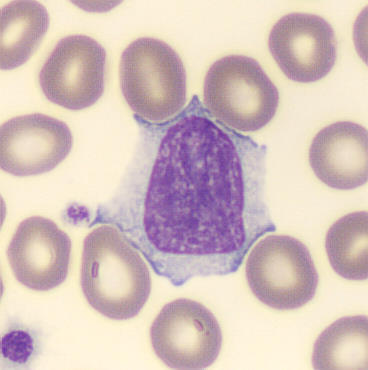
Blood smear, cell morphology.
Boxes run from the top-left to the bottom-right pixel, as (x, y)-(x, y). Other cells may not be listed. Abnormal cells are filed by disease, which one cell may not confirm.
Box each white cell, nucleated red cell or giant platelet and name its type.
Hyperbasophilic/activated lymphocyte: (115, 102)-(275, 285)